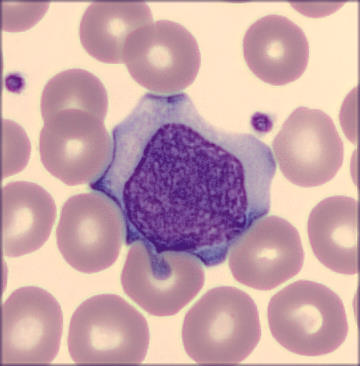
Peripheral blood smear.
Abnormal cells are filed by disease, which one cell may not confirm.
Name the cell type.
The cell is a hyperbasophilic/activated lymphocyte.